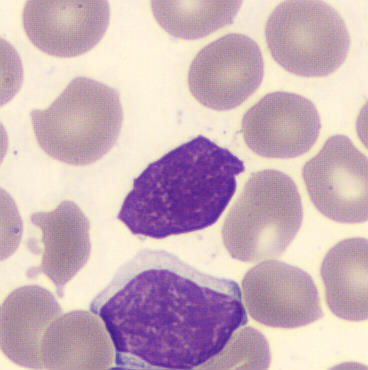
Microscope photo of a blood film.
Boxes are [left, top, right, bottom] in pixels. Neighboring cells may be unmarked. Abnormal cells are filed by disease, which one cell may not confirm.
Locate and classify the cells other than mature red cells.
Chronic lymphocytic leukemia cell: [90, 256, 267, 370]
Lysed cell: [117, 134, 242, 243]